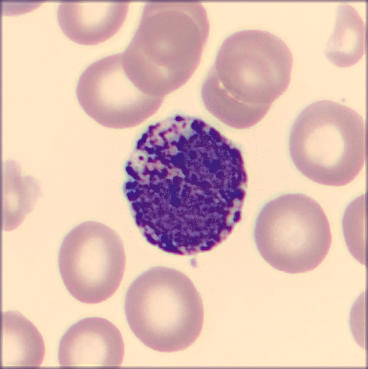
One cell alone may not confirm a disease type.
Blood smear, cell morphology.
Classified as a basophil.